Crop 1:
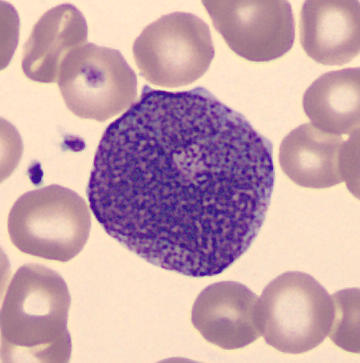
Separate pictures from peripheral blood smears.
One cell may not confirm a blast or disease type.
Promyelocyte.
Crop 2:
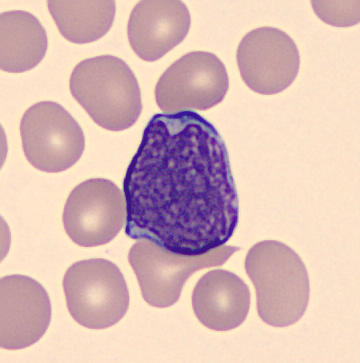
Lymphoblast.